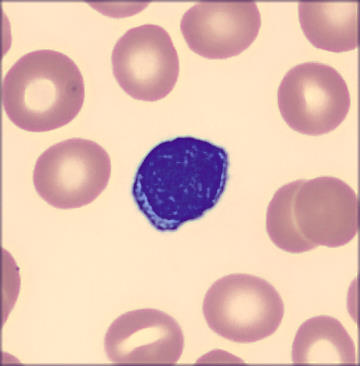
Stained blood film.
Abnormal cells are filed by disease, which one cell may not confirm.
This is a lymphocyte.